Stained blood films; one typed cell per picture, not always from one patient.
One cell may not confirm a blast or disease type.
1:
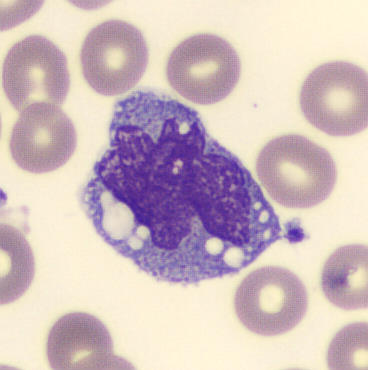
Monocyte.
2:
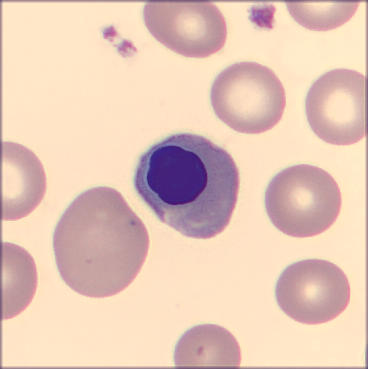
Erythroblast.